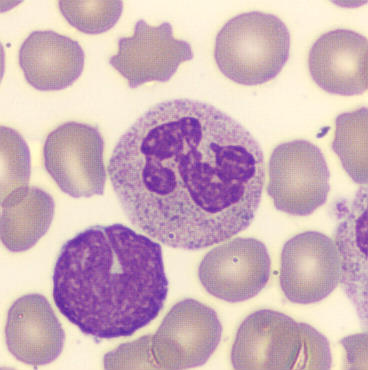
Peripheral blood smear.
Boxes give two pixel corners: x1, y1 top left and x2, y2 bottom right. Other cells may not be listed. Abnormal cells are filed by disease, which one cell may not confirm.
Neutrophil: x1=105 y1=97 x2=269 y2=252